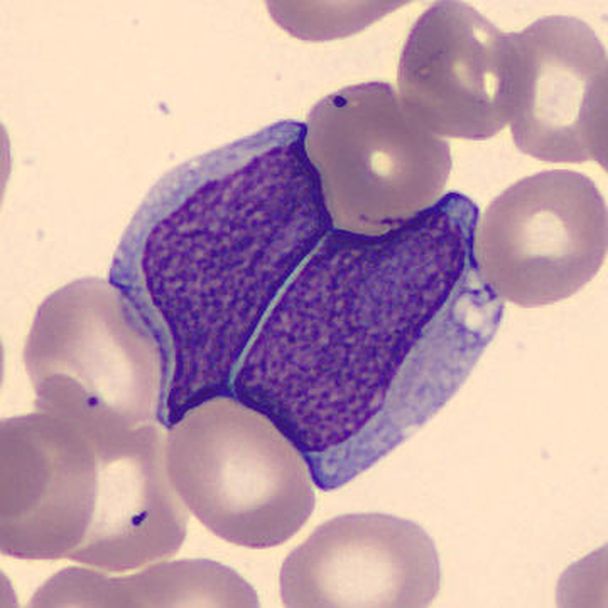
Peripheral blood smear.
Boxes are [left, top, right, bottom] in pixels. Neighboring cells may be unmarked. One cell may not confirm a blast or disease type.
Myeloblast: [99, 105, 347, 385]